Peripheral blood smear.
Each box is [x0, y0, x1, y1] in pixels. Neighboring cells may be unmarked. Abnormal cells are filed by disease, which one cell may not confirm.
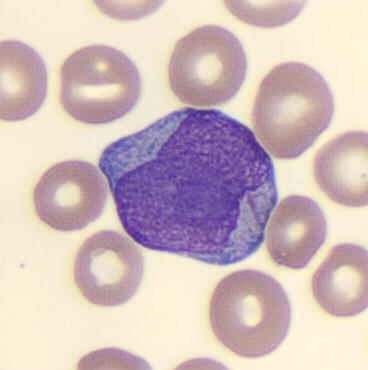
[97, 104, 281, 268]: myeloblast